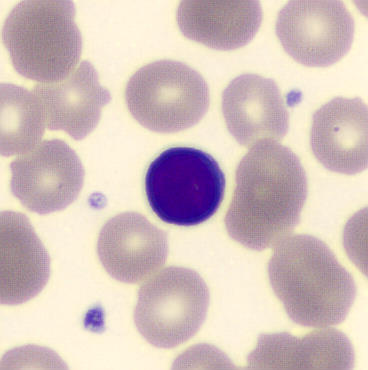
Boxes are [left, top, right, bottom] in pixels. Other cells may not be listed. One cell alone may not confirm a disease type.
Microscope photo of a blood film.
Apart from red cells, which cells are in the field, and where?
Chronic lymphocytic leukemia cell: [142, 140, 227, 227]